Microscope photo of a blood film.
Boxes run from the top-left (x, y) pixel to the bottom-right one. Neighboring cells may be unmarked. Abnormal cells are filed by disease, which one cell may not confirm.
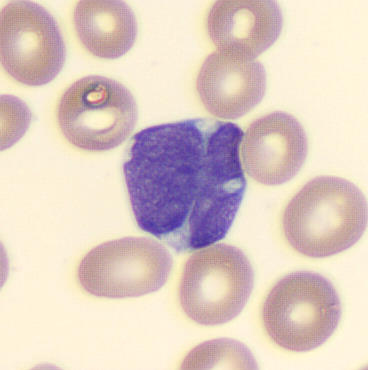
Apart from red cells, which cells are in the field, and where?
Undifferentiated blast: (118, 107) to (256, 255)